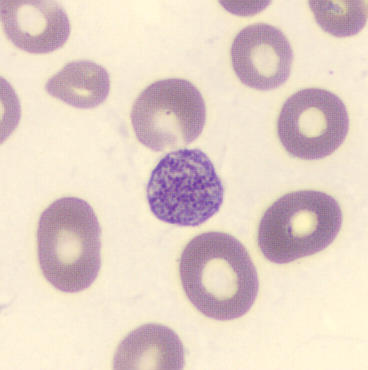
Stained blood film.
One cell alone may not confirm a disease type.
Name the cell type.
The cell is a giant platelet.